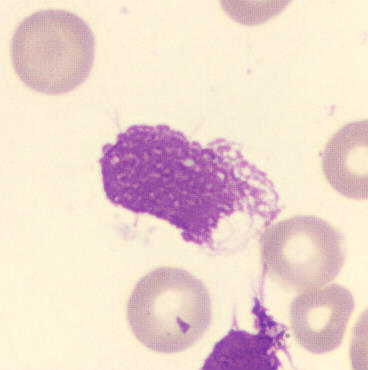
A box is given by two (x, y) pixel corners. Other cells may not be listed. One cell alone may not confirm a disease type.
Stained blood film.
Lysed cell: (98, 121)-(280, 258)